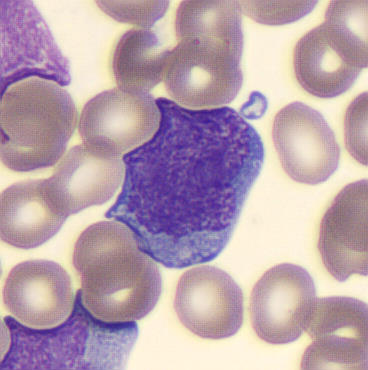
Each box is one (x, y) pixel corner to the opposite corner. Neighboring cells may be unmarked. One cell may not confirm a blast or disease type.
Peripheral blood smear.
Myeloblast: (107, 99) to (270, 271)